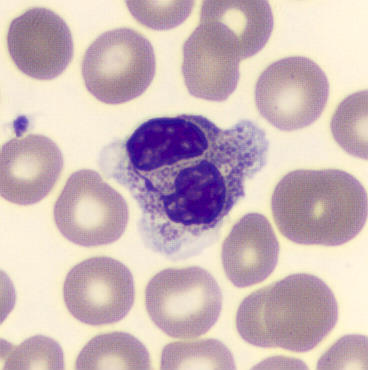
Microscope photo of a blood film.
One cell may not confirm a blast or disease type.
The cell is a neutrophil.